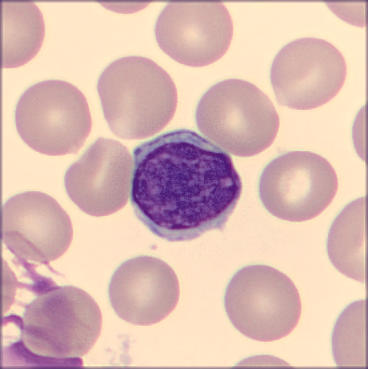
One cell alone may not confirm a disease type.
Peripheral blood smear.
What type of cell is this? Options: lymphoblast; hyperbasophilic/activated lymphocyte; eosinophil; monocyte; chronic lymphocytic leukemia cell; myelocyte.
Chronic lymphocytic leukemia cell.